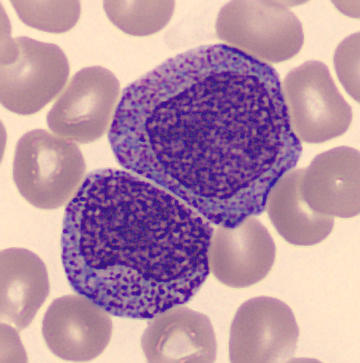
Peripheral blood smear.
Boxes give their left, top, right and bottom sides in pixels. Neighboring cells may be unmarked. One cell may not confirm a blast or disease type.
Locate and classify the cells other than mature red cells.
Promyelocyte: left=57, top=168, right=212, bottom=320
Promyelocyte: left=109, top=43, right=298, bottom=227